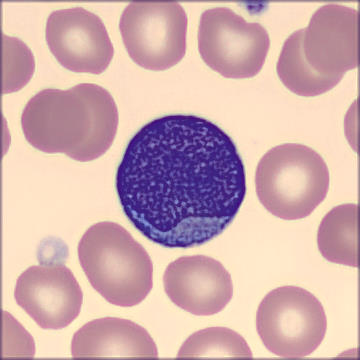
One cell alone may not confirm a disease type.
Blood smear, cell morphology.
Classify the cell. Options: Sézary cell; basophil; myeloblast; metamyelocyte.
This is a myeloblast.